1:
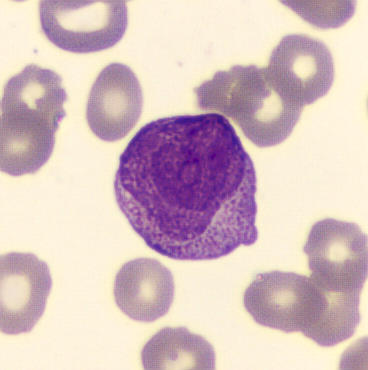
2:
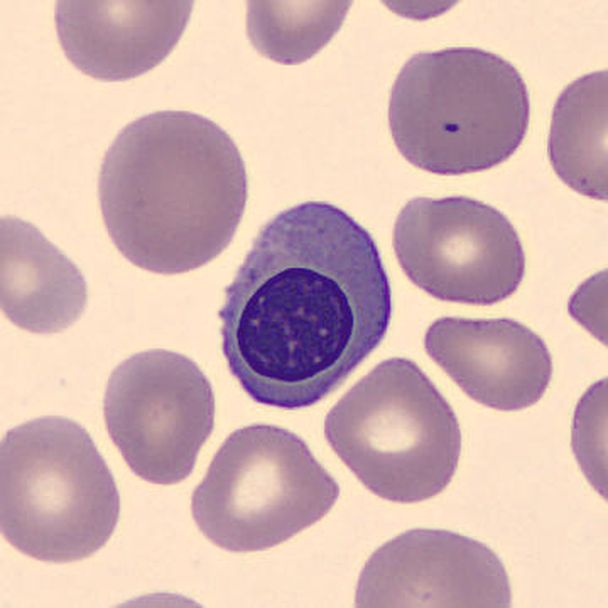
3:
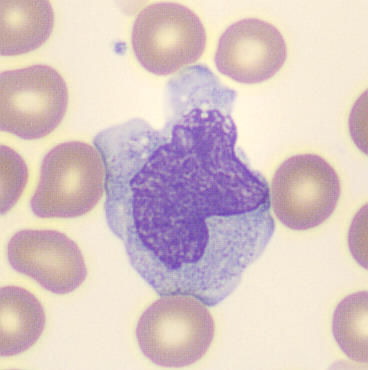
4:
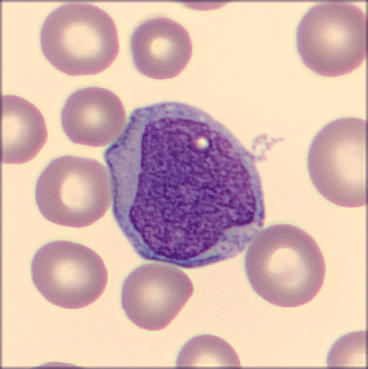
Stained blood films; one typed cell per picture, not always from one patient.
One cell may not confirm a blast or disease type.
1: acute promyelocytic leukemia (AML-M3) cell
2: erythroblast
3: monocyte
4: monocyte